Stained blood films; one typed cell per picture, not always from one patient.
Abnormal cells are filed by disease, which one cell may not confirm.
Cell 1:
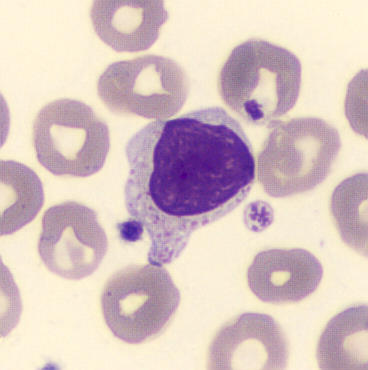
Large granular lymphocyte.
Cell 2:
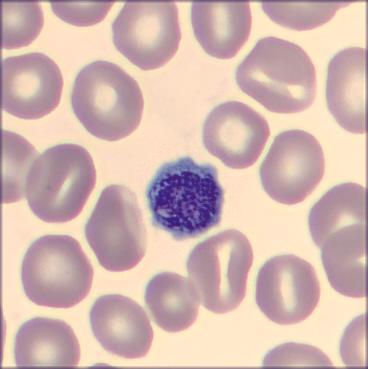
Giant platelet.
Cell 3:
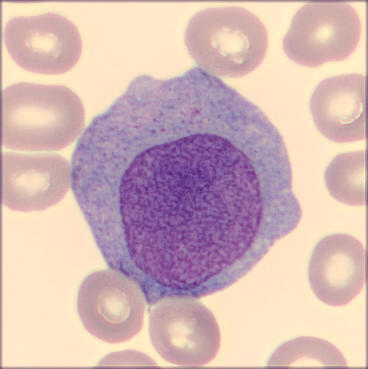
Monoblast.
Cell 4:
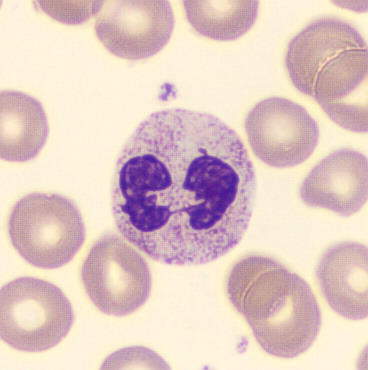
Neutrophil.
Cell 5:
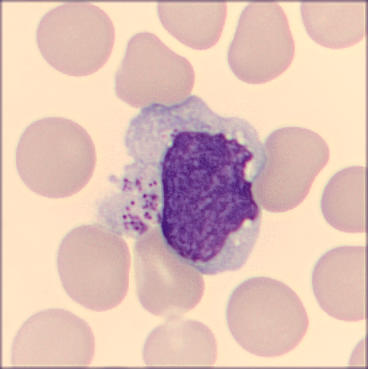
Large granular lymphocyte.
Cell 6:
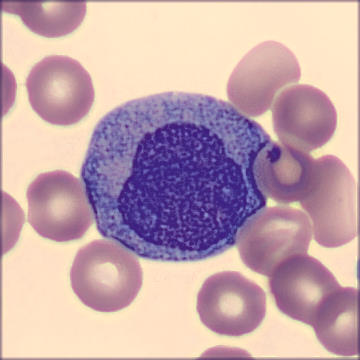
Acute promyelocytic leukemia (AML-M3) cell.
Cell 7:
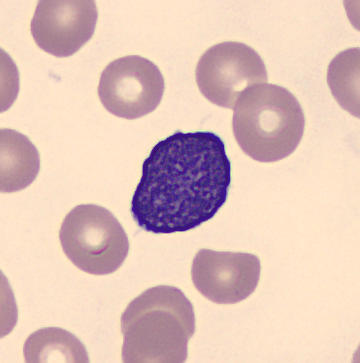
Lymphocyte.
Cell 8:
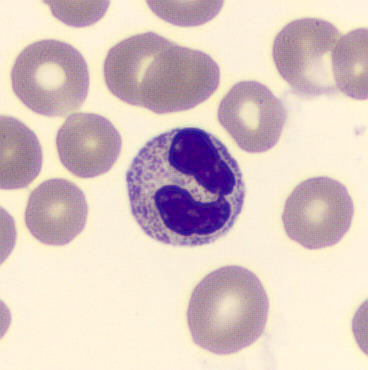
Neutrophil.